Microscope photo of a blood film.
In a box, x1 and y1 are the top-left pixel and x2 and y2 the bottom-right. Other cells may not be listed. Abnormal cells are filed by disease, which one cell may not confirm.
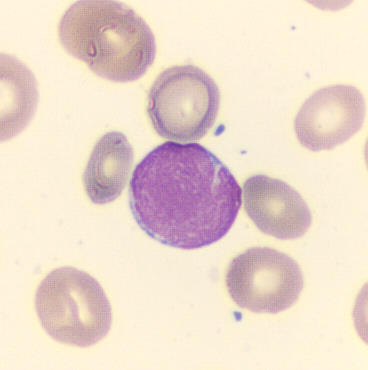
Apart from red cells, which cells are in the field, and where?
Lymphoblast: x1=128 y1=138 x2=242 y2=251